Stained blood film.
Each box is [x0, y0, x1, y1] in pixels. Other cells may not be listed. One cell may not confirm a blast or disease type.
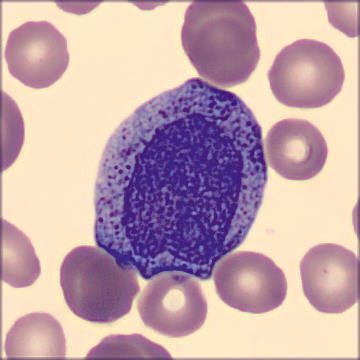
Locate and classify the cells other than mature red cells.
Acute promyelocytic leukemia (AML-M3) cell: [92, 75, 269, 282]